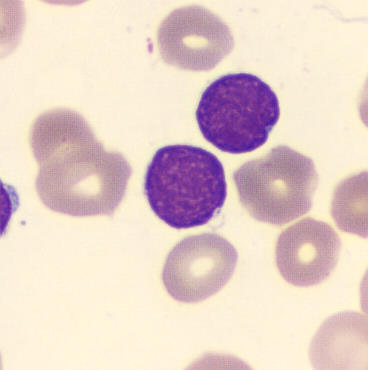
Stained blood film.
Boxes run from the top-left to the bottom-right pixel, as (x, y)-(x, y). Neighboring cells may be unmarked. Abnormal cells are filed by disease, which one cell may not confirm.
Follicular lymphoma cell: (143, 141)-(227, 229)
Follicular lymphoma cell: (195, 69)-(280, 155)